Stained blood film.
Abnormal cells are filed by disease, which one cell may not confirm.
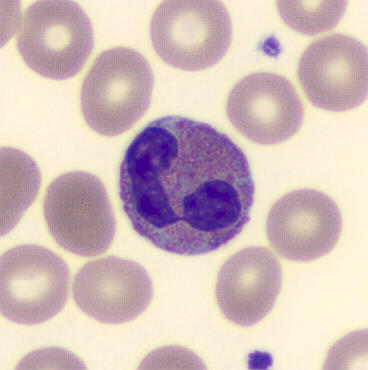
Eosinophil.